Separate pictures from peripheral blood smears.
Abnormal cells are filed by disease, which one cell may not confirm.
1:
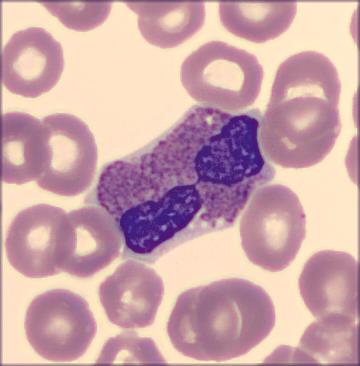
Eosinophil.
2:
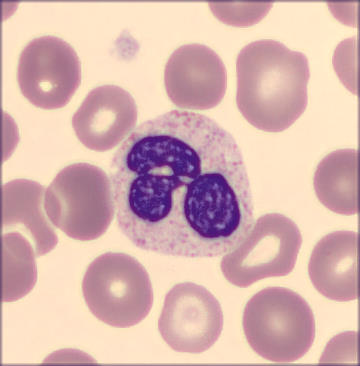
Neutrophil.
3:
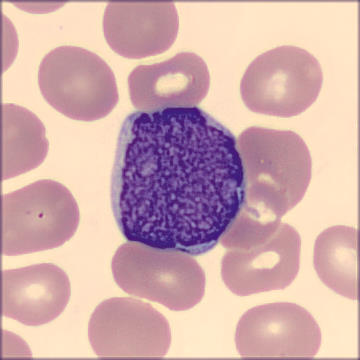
Undifferentiated blast.